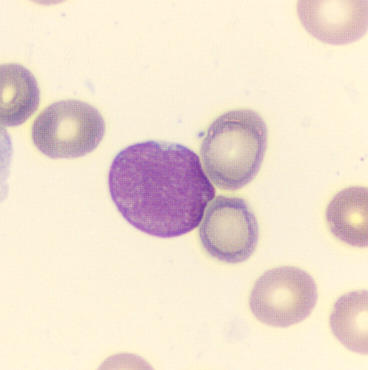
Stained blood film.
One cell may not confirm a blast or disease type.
Lymphoblast.